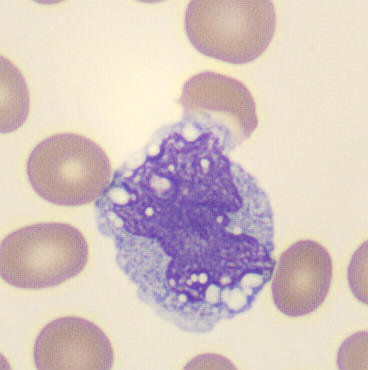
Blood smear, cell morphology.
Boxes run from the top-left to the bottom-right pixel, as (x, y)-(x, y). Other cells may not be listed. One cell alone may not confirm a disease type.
Monocyte: (92, 114)-(278, 336)